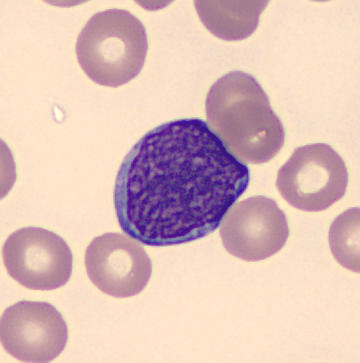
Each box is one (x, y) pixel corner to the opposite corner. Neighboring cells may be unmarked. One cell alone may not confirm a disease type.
Stained blood film.
Lymphoblast: (110, 117) to (249, 248)